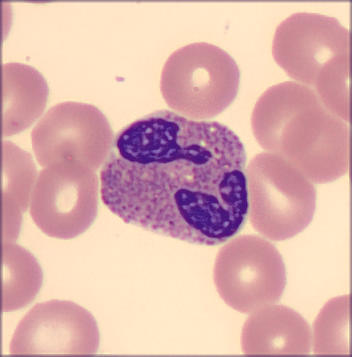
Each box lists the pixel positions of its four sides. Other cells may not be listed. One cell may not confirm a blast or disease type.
Microscope photo of a blood film.
left=99, top=108, right=249, bottom=248: eosinophil